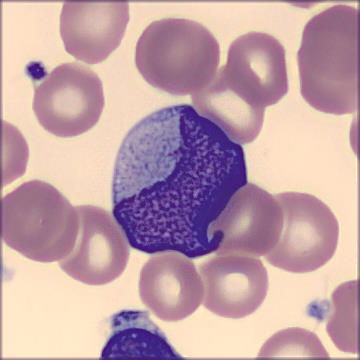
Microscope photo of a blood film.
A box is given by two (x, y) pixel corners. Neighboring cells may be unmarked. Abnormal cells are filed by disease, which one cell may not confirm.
Myeloblast: (109, 104)-(247, 259)